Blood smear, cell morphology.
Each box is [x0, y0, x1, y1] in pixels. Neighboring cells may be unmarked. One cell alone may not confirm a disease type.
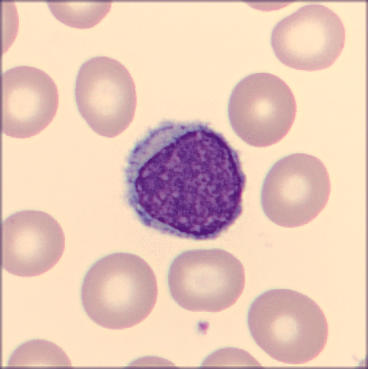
Marginal zone lymphoma cell: [123, 117, 245, 241]